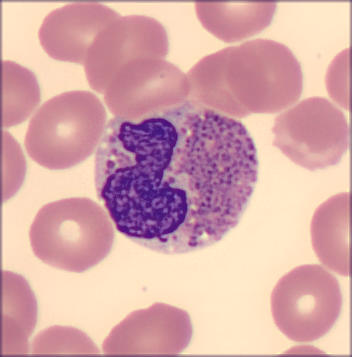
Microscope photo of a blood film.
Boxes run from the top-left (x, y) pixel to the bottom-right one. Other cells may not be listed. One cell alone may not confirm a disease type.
(92, 95) to (260, 256): eosinophil